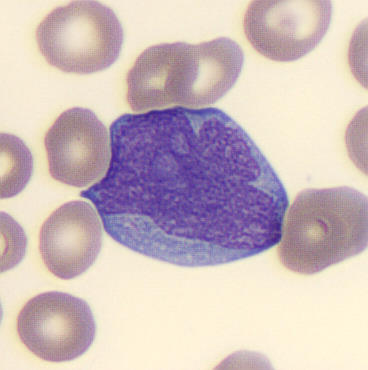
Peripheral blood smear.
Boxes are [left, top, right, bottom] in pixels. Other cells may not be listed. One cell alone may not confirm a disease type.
Myeloblast: [81, 101, 291, 272]